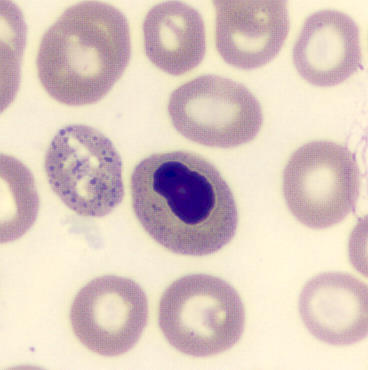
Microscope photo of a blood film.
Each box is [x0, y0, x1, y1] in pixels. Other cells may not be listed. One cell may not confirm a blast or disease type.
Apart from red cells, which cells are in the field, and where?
Erythroblast: [128, 146, 242, 258]